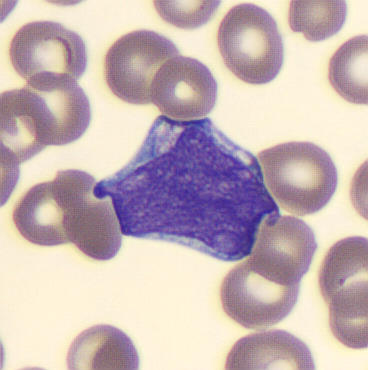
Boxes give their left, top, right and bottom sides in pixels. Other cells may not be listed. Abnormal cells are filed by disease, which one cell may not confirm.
Microscope photo of a blood film.
Undifferentiated blast: left=98, top=105, right=279, bottom=263